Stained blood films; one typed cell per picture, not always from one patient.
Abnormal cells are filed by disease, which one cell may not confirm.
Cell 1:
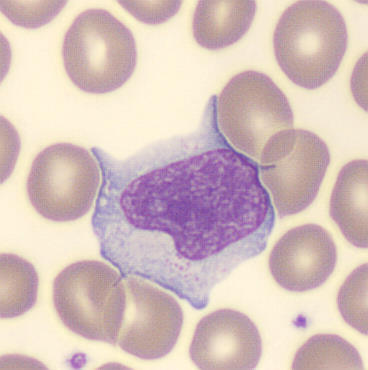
Large granular lymphocyte.
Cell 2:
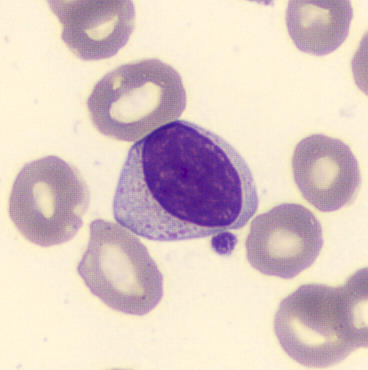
Large granular lymphocyte.
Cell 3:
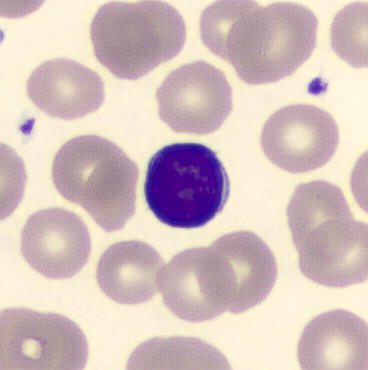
Chronic lymphocytic leukemia cell.
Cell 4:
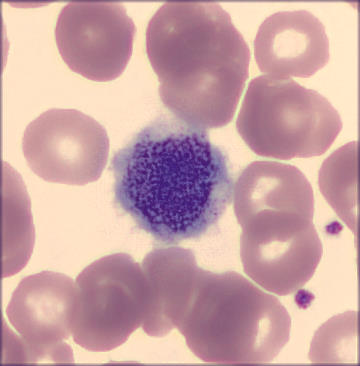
Giant platelet.